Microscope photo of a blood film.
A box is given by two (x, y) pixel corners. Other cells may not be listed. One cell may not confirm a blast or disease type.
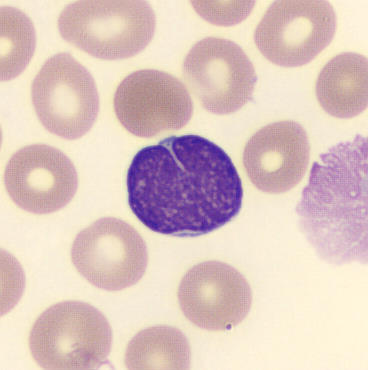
Mantle cell lymphoma cell: (125, 132)-(244, 241)